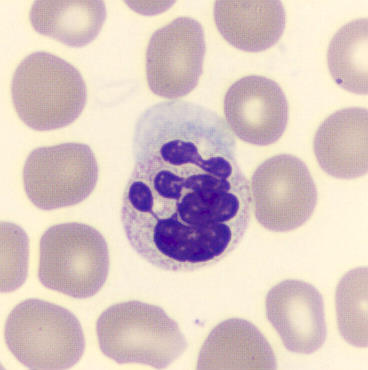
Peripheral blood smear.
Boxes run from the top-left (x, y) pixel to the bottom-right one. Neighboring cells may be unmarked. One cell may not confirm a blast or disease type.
(117, 101) to (257, 274): neutrophil